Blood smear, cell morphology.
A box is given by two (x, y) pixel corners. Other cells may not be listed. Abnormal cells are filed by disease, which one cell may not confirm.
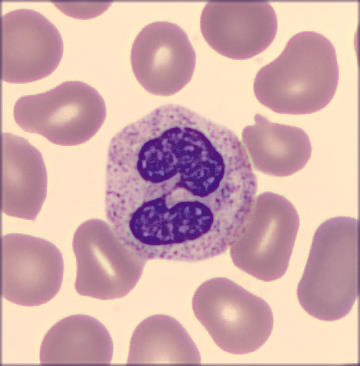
Neutrophil: (100, 103)-(254, 264)